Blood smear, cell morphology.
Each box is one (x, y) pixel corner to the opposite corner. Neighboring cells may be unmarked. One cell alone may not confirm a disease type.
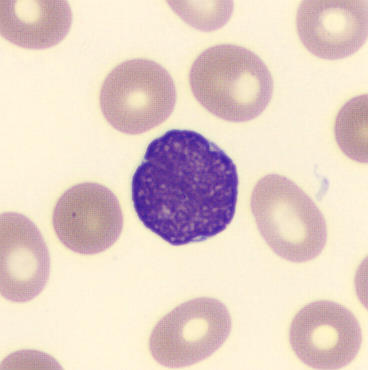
Mantle cell lymphoma cell: (129, 126) to (241, 248)